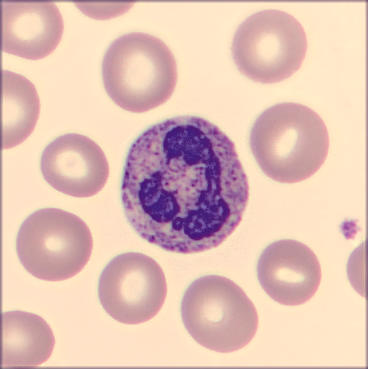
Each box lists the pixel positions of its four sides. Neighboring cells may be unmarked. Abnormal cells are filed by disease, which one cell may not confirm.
Microscope photo of a blood film.
Neutrophil: left=117, top=114, right=250, bottom=256